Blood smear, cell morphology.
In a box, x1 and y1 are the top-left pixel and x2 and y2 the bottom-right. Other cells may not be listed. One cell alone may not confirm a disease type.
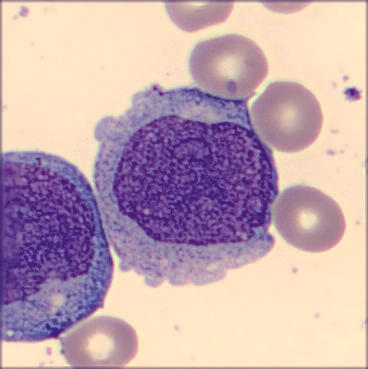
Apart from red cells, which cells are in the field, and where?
Monoblast: x1=0 y1=143 x2=96 y2=334
Monoblast: x1=93 y1=83 x2=277 y2=289